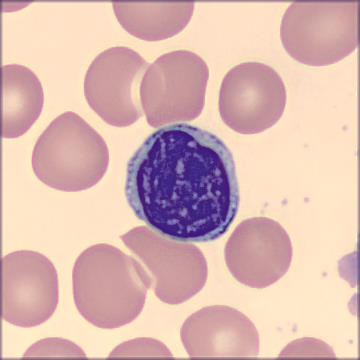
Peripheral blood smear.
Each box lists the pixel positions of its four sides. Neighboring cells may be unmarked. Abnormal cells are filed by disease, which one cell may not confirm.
Chronic lymphocytic leukemia cell: left=125, top=121, right=241, bottom=244